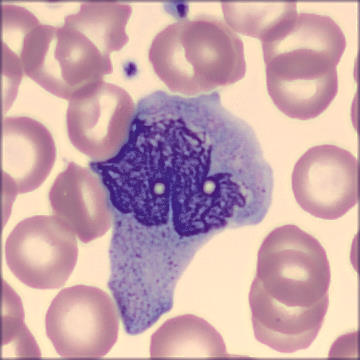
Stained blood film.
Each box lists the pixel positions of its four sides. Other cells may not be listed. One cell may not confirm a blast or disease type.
Monocyte: left=94, top=88, right=269, bottom=332